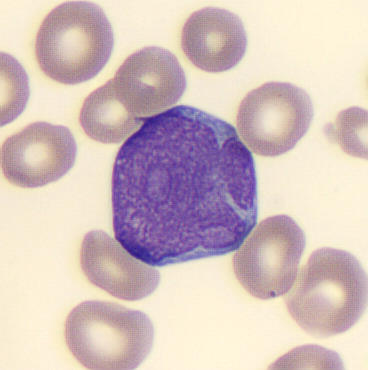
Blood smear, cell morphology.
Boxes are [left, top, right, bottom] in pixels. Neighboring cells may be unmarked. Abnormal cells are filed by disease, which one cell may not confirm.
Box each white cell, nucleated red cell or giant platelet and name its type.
Myeloblast: [107, 103, 261, 269]